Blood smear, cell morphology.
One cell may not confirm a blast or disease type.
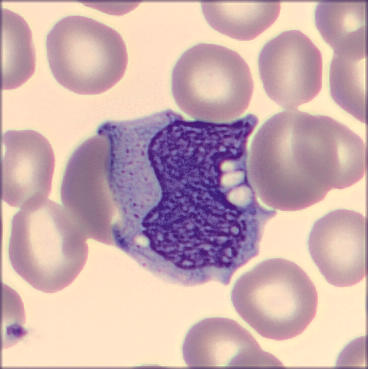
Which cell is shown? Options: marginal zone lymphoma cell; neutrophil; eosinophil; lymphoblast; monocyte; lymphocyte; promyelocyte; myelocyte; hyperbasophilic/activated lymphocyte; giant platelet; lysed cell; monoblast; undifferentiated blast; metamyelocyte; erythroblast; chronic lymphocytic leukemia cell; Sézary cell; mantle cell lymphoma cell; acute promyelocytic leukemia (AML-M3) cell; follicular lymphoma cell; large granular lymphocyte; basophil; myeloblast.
The cell is a monocyte.